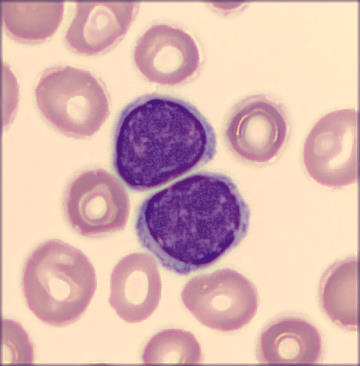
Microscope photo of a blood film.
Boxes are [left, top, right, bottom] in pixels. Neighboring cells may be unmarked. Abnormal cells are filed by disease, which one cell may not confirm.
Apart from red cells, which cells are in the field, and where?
Chronic lymphocytic leukemia cell: [110, 92, 216, 191]
Chronic lymphocytic leukemia cell: [133, 171, 251, 275]